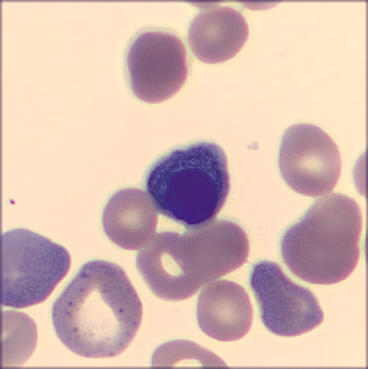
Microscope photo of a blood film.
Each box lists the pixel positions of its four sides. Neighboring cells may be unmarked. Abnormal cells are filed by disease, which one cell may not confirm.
Erythroblast: left=142, top=138, right=231, bottom=225